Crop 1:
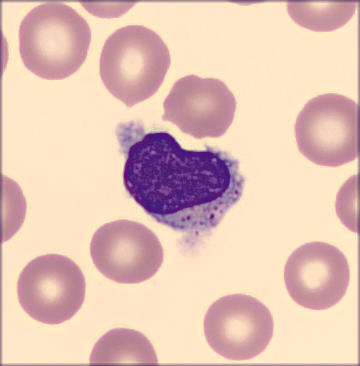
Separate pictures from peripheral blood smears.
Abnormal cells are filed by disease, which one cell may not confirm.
Large granular lymphocyte.
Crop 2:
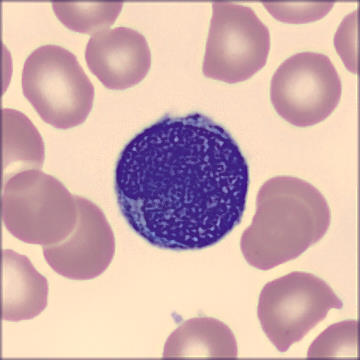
Undifferentiated blast.